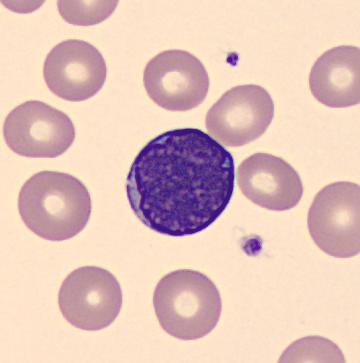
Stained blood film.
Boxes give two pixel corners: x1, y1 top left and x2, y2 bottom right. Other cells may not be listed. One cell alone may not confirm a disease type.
x1=124 y1=125 x2=236 y2=238: lymphoblast